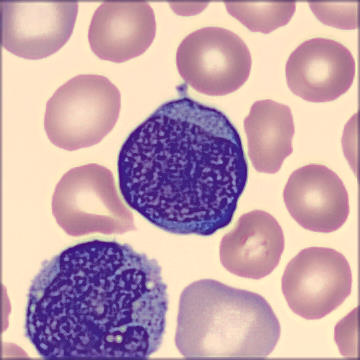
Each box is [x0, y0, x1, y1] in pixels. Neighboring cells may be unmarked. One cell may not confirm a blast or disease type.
Microscope photo of a blood film.
Monocyte: [17, 253, 195, 352]
Lymphoblast: [118, 96, 250, 239]